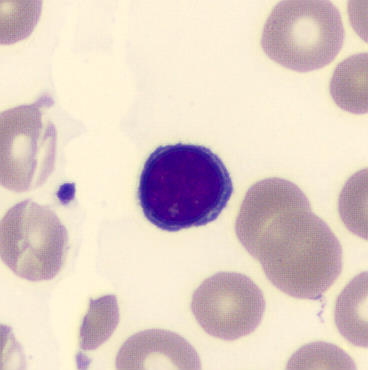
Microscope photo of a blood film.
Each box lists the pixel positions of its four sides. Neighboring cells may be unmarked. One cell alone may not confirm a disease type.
left=135, top=138, right=236, bottom=233: lymphocyte